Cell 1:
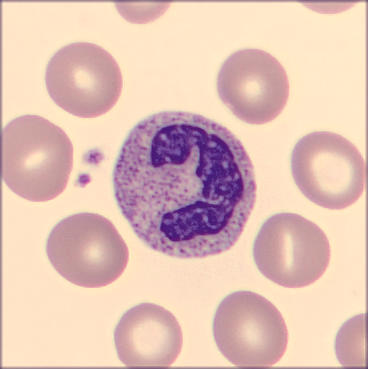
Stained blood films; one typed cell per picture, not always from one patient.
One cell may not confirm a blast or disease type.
Neutrophil.
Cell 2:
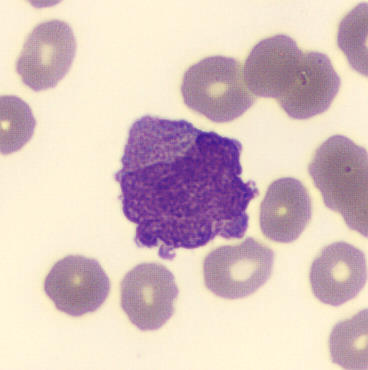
Acute promyelocytic leukemia (AML-M3) cell.
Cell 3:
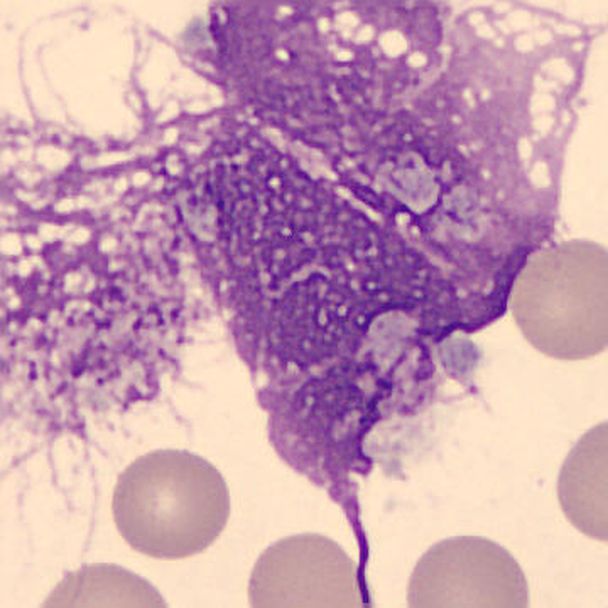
Lysed cell.
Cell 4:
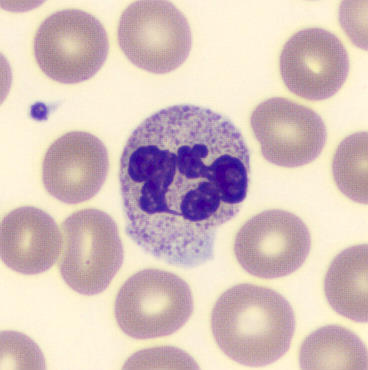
Neutrophil.
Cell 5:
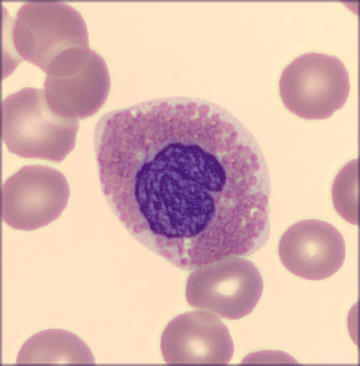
Eosinophil.
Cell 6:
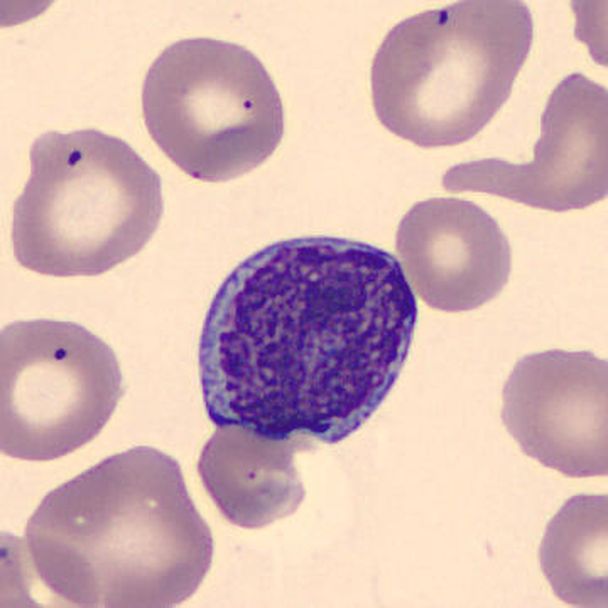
Myeloblast.
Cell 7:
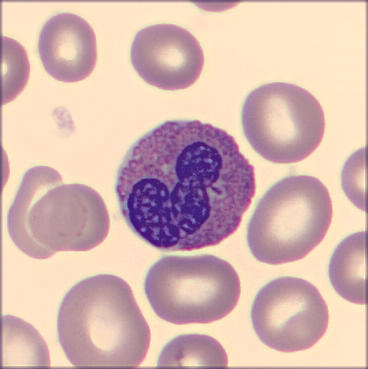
Eosinophil.
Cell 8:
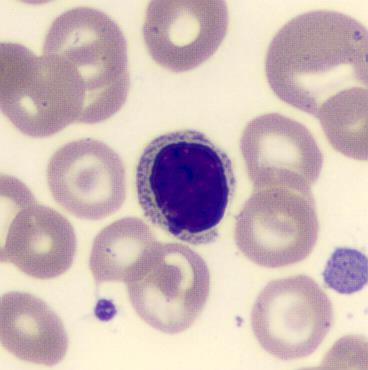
Erythroblast.